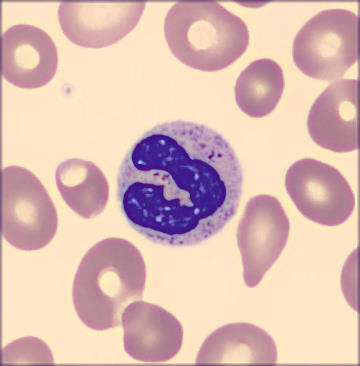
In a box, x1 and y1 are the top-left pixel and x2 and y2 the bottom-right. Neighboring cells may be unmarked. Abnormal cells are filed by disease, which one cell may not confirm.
Microscope photo of a blood film.
x1=115 y1=119 x2=244 y2=249: neutrophil